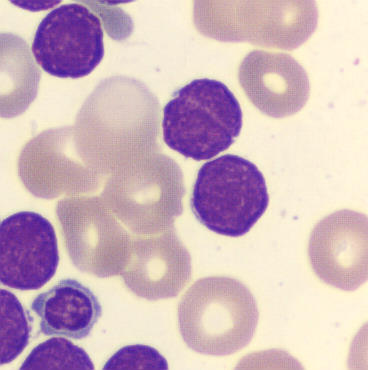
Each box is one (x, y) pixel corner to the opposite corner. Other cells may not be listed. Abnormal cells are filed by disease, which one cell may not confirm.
Blood smear, cell morphology.
(30, 2) to (112, 79): follicular lymphoma cell
(161, 78) to (242, 159): follicular lymphoma cell
(188, 153) to (271, 237): follicular lymphoma cell
3 cells are marked: follicular lymphoma cell (3).